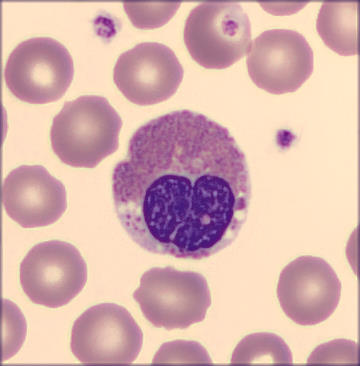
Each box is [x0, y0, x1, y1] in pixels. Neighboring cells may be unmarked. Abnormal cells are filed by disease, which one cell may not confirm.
Blood smear, cell morphology.
[110, 108, 252, 262]: eosinophil